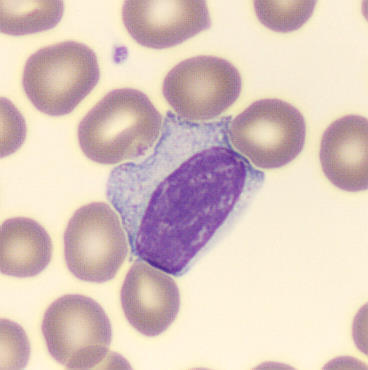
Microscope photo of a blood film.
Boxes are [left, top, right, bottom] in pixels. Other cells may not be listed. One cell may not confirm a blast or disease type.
Hyperbasophilic/activated lymphocyte: [102, 109, 267, 282]